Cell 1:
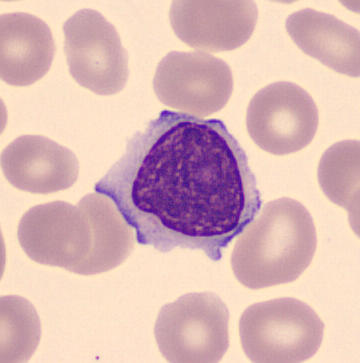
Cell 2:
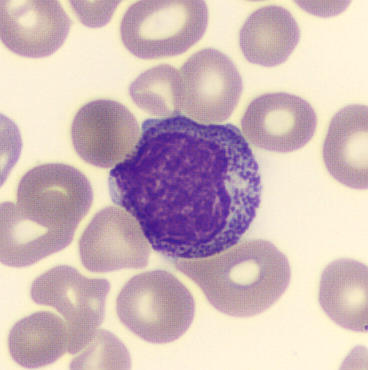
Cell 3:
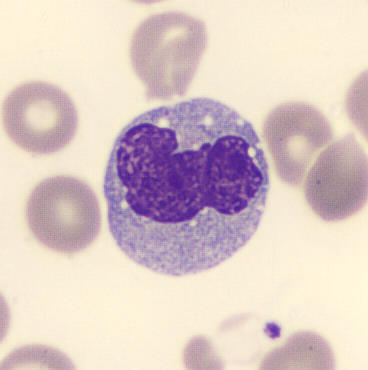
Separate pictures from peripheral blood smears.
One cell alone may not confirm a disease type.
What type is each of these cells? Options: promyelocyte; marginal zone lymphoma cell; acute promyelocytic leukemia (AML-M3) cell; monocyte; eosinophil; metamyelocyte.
Cell 1: marginal zone lymphoma cell
Cell 2: promyelocyte
Cell 3: monocyte